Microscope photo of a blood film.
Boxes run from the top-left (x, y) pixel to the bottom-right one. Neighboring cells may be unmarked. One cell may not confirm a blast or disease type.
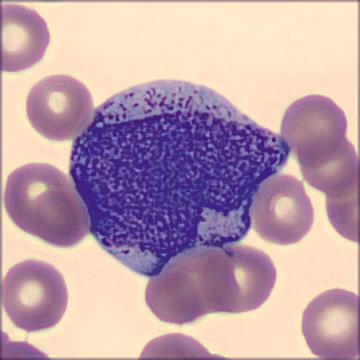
Acute promyelocytic leukemia (AML-M3) cell: (64, 76) to (291, 274)